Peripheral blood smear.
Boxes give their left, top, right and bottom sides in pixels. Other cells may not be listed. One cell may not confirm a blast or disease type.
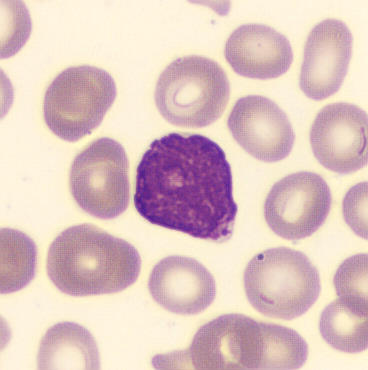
Lymphoblast: left=131, top=127, right=240, bottom=242